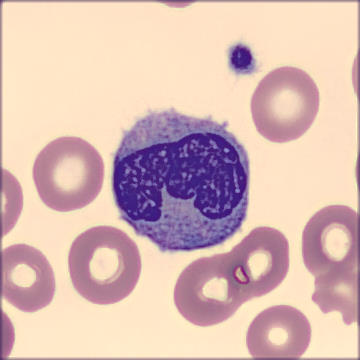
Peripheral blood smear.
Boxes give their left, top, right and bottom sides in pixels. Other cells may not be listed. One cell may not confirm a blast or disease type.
Monocyte: left=110, top=107, right=253, bottom=255